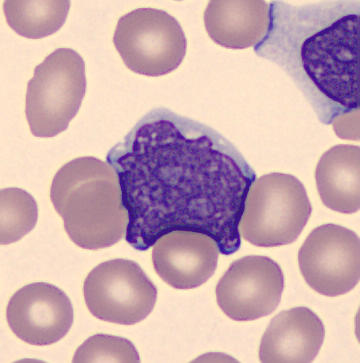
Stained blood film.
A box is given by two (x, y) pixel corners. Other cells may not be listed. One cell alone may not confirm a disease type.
(105, 107)-(257, 256): lymphoblast